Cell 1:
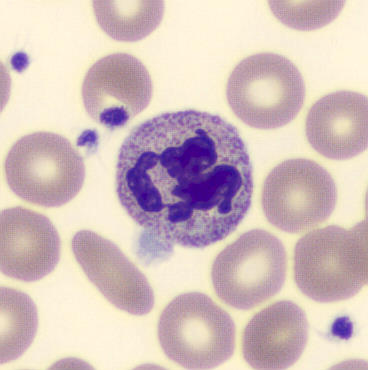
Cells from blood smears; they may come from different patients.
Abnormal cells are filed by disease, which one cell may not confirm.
Neutrophil.
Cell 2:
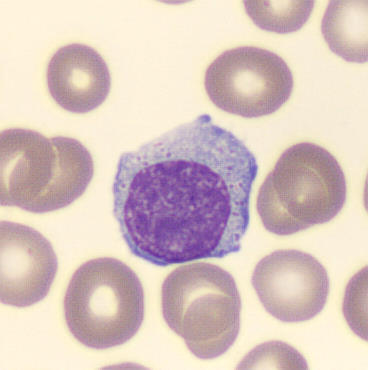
Large granular lymphocyte.
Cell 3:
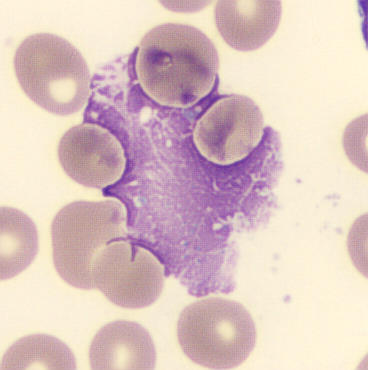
Lysed cell.